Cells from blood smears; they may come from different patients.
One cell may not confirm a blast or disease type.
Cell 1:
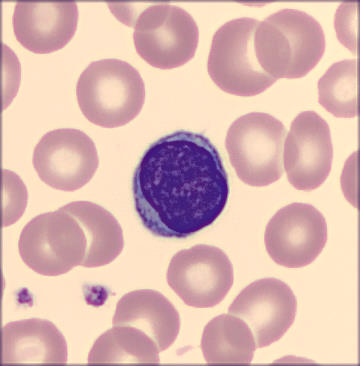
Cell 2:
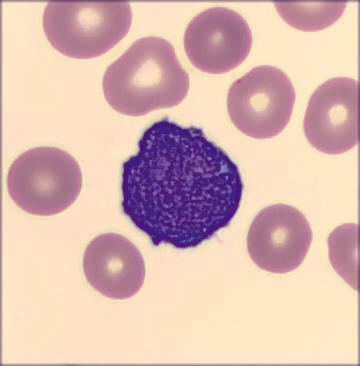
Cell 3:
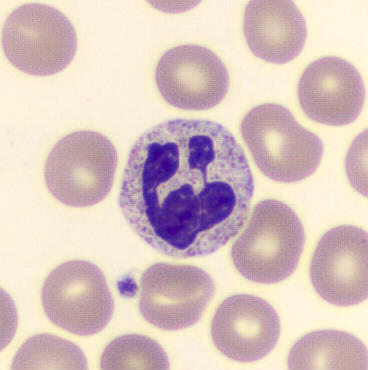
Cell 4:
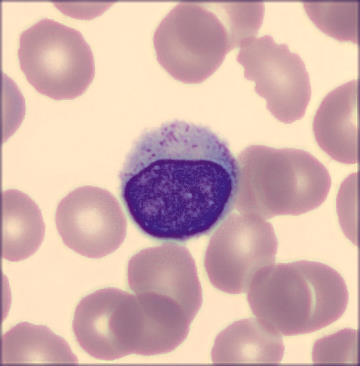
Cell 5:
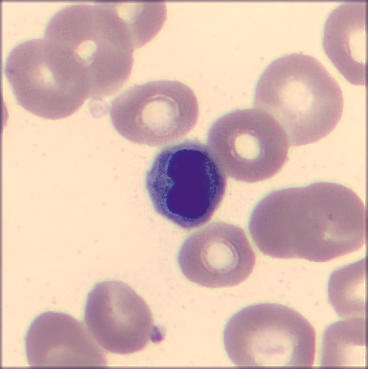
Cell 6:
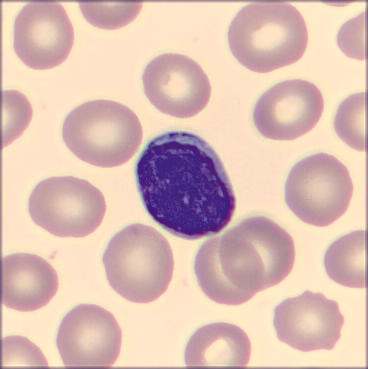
Cell 1: lymphocyte
Cell 2: lymphoblast
Cell 3: neutrophil
Cell 4: large granular lymphocyte
Cell 5: erythroblast
Cell 6: chronic lymphocytic leukemia cell